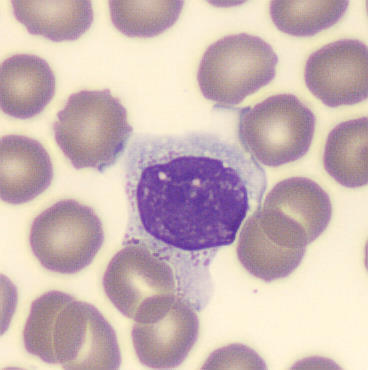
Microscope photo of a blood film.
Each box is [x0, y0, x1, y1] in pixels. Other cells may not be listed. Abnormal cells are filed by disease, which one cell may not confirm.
Large granular lymphocyte: [123, 128, 259, 257]